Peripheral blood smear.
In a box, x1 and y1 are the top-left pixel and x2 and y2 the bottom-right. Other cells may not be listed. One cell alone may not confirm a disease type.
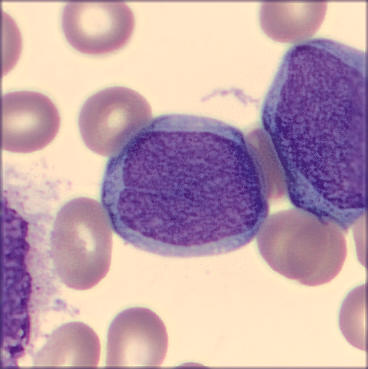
Monoblast: x1=97 y1=113 x2=269 y2=261
Monoblast: x1=265 y1=12 x2=368 y2=224